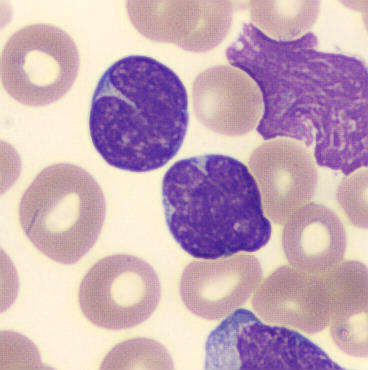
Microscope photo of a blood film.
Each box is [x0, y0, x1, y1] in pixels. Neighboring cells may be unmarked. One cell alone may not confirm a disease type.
Mantle cell lymphoma cell: [88, 53, 189, 175]
Mantle cell lymphoma cell: [159, 151, 270, 261]
Lysed cell: [229, 22, 368, 157]
3 cells are marked: mantle cell lymphoma cell (2) and lysed cell (1).